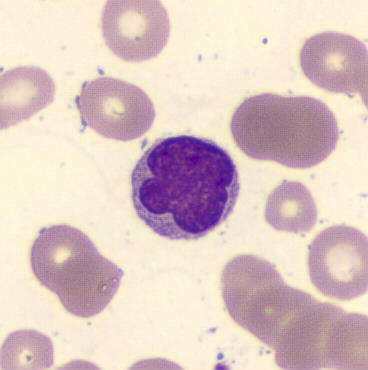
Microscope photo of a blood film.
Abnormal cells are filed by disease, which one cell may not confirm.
Lymphocyte.